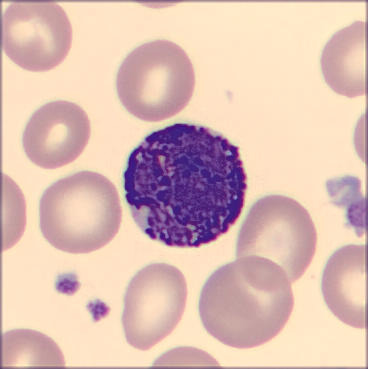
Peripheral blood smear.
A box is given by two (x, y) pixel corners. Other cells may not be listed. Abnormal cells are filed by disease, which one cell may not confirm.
(120, 121)-(248, 249): basophil